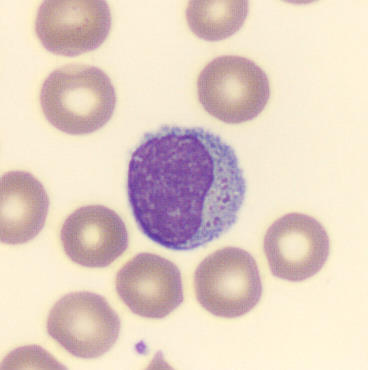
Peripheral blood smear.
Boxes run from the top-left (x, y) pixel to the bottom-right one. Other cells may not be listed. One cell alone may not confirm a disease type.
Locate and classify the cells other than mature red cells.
Large granular lymphocyte: (123, 122) to (248, 252)